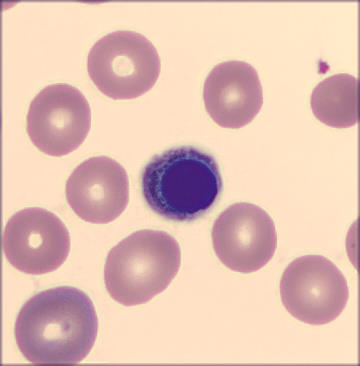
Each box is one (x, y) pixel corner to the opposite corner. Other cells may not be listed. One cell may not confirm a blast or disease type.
Peripheral blood smear.
(137, 144) to (225, 221): erythroblast